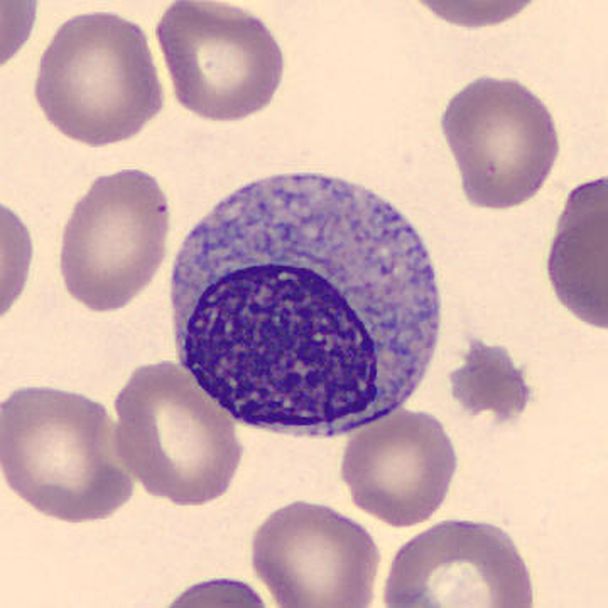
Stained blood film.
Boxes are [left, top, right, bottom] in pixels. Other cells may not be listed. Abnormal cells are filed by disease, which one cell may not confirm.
[168, 171, 444, 442]: myelocyte